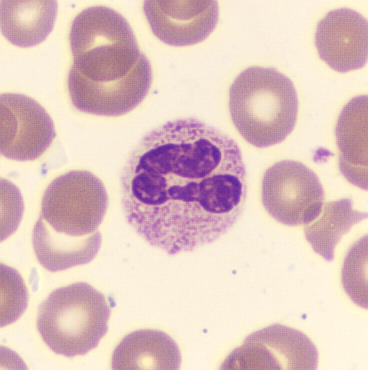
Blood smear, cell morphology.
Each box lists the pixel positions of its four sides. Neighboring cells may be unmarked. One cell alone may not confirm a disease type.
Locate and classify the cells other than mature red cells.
Neutrophil: left=117, top=116, right=251, bottom=258